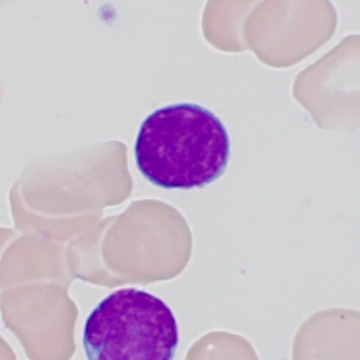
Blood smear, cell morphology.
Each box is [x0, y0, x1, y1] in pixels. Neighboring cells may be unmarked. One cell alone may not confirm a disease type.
Follicular lymphoma cell: [76, 282, 183, 360]
Follicular lymphoma cell: [127, 94, 237, 196]